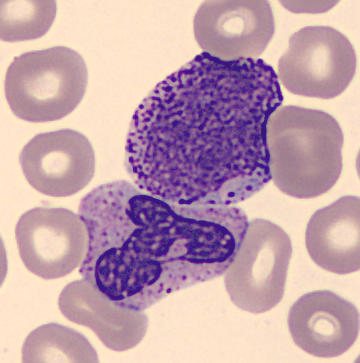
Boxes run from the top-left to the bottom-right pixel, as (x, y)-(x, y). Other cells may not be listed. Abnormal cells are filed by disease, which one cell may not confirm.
Peripheral blood smear.
(122, 50)-(281, 210): promyelocyte